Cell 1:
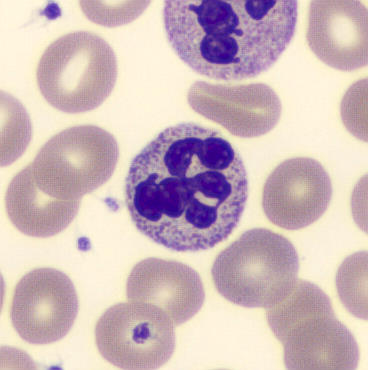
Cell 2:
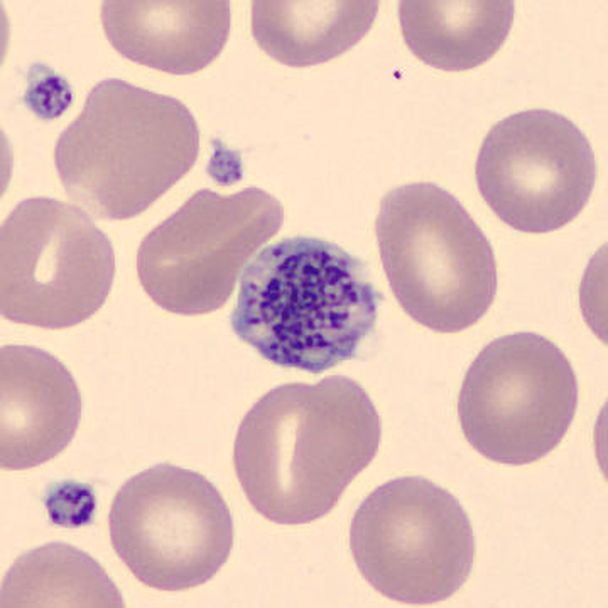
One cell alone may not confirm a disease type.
Separate pictures from peripheral blood smears.
Cell 1: neutrophil
Cell 2: giant platelet